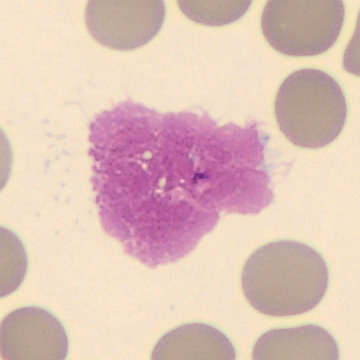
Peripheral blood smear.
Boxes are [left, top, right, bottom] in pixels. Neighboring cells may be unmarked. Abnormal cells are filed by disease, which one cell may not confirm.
Lysed cell: [83, 98, 256, 272]